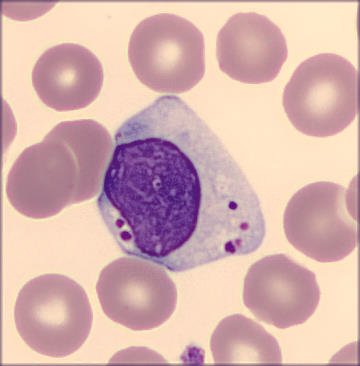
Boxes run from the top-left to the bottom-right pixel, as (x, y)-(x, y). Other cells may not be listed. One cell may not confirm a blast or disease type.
Microscope photo of a blood film.
Large granular lymphocyte: (94, 96)-(264, 273)